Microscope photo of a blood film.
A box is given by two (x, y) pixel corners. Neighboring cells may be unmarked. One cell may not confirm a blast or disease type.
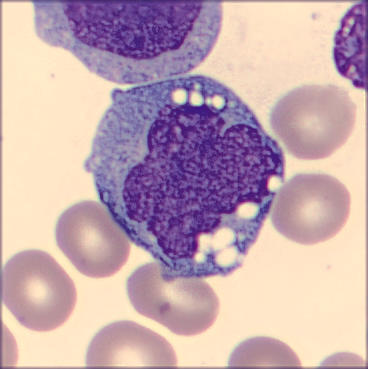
Monoblast: (50, 5)-(222, 65)
Monoblast: (83, 72)-(284, 282)